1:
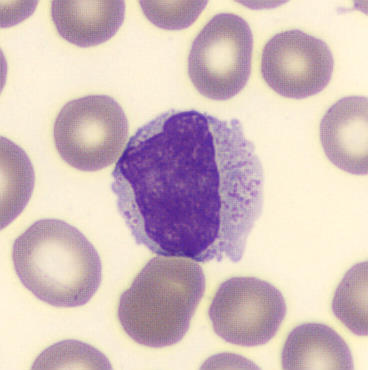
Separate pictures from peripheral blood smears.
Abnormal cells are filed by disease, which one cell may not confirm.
Large granular lymphocyte.
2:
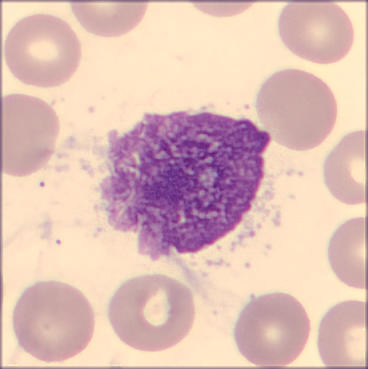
Lysed cell.
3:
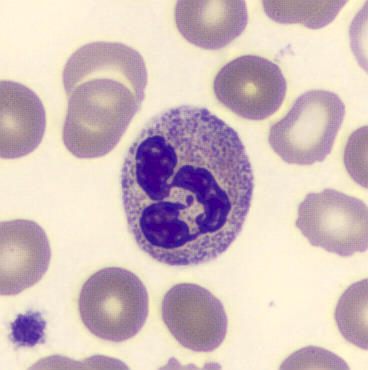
Neutrophil.